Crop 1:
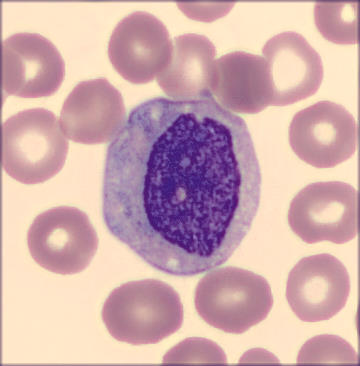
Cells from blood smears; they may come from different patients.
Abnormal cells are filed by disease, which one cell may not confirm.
Monocyte.
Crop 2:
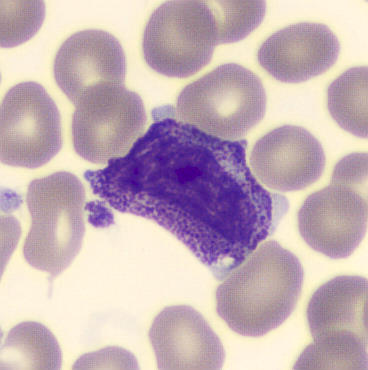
Myelocyte.
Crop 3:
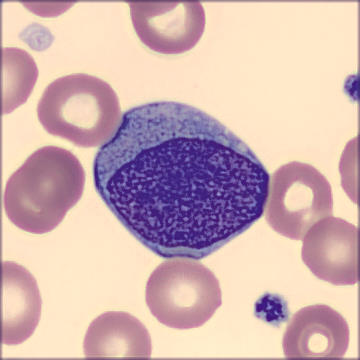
Myeloblast.
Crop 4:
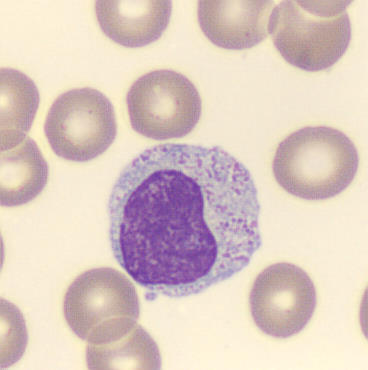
Large granular lymphocyte.
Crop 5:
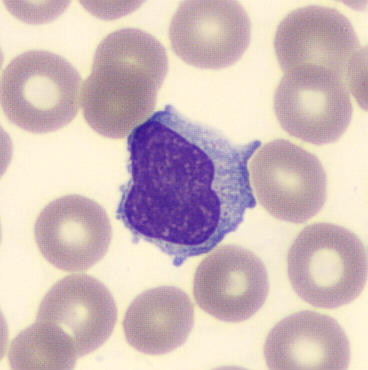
Hyperbasophilic/activated lymphocyte.
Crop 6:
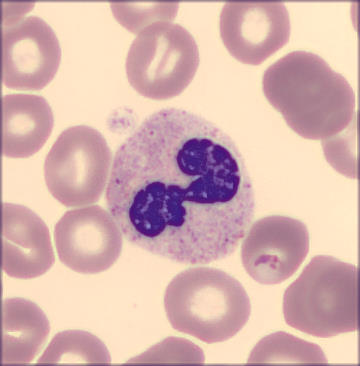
Neutrophil.
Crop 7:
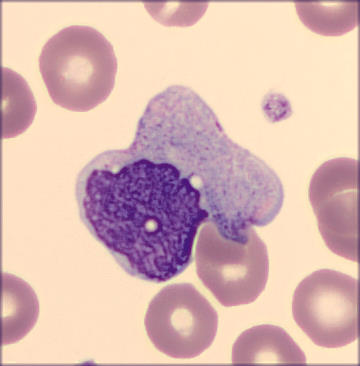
Monocyte.
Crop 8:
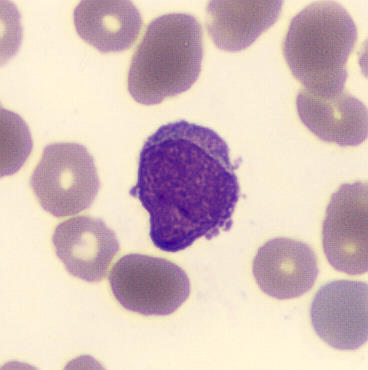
Acute promyelocytic leukemia (AML-M3) cell.